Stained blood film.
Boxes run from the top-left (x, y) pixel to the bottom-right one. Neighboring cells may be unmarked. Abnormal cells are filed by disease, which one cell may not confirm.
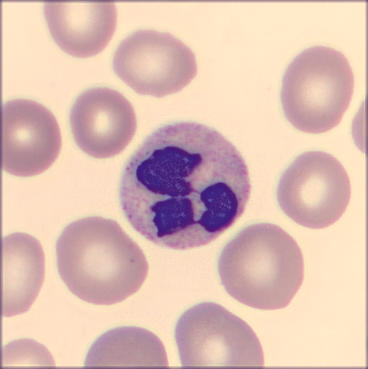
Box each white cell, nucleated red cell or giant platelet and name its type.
Neutrophil: (117, 120) to (251, 250)